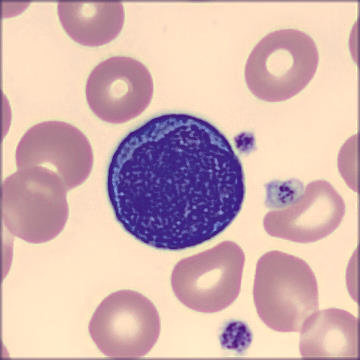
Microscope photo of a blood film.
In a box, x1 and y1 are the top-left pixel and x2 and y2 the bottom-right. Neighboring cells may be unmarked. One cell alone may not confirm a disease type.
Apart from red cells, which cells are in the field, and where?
Myeloblast: x1=103 y1=110 x2=246 y2=253